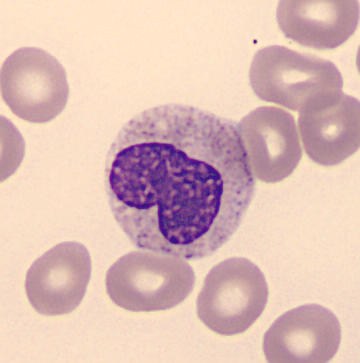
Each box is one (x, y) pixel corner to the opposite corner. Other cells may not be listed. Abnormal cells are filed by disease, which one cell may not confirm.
Microscope photo of a blood film.
Metamyelocyte: (103, 100) to (253, 262)